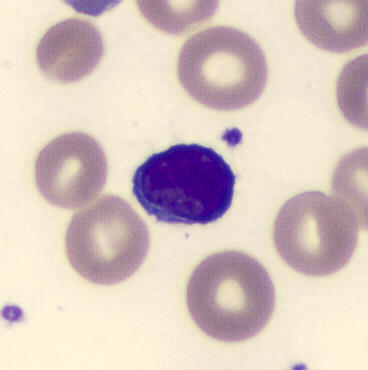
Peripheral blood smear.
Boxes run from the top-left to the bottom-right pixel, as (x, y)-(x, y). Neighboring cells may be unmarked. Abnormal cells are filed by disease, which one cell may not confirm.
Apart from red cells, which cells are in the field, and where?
Lymphocyte: (131, 139)-(236, 227)